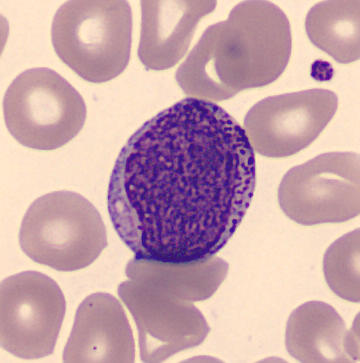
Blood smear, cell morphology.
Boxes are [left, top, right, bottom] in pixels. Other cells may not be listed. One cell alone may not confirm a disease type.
[105, 98, 257, 267]: myeloblast